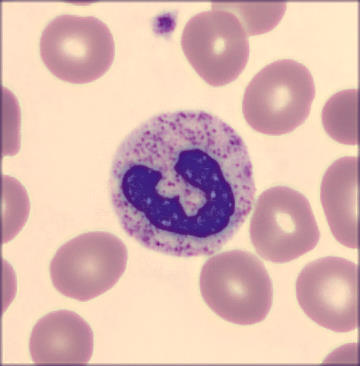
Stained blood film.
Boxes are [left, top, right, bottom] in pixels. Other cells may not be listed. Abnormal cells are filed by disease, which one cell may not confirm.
Neutrophil: [108, 108, 255, 259]